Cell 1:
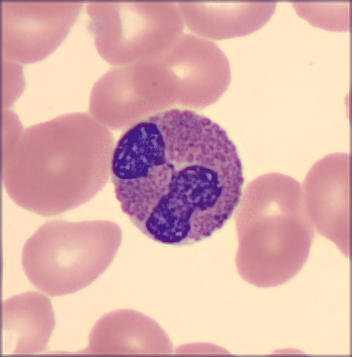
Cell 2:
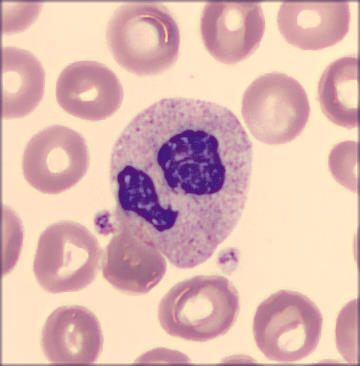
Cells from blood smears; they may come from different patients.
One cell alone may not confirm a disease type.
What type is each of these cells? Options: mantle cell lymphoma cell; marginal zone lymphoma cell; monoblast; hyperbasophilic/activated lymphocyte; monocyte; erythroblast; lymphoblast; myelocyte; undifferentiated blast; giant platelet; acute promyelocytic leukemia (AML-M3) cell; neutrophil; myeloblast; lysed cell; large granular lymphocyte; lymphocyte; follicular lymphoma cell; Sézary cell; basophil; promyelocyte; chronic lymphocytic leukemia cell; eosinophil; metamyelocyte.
Cell 1: eosinophil
Cell 2: neutrophil